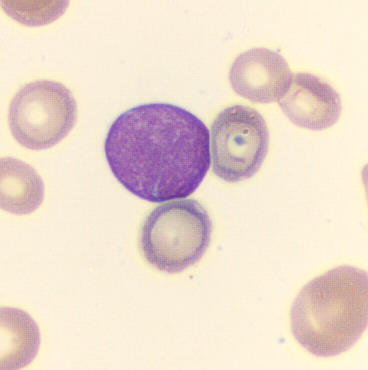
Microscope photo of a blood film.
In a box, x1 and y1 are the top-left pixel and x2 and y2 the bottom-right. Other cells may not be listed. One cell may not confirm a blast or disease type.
x1=101 y1=98 x2=214 y2=205: lymphoblast